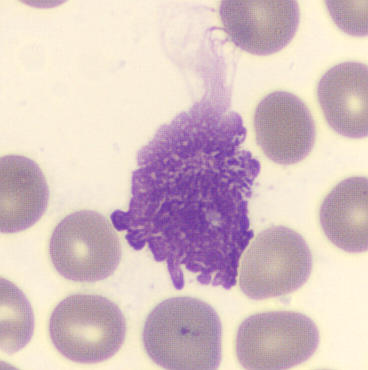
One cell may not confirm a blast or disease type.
Stained blood film.
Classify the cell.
This is a lysed cell.